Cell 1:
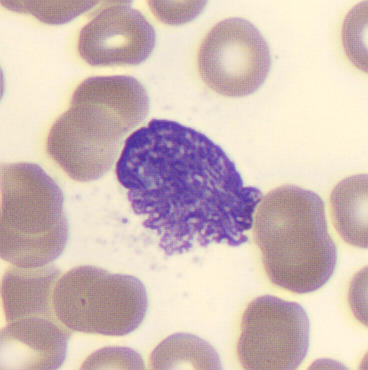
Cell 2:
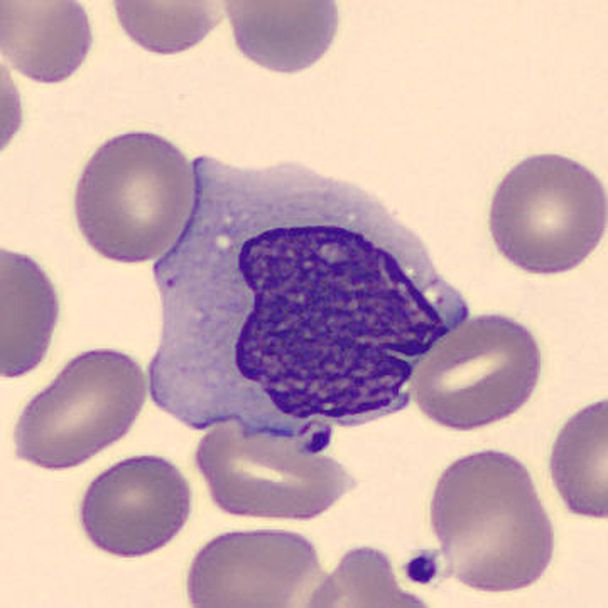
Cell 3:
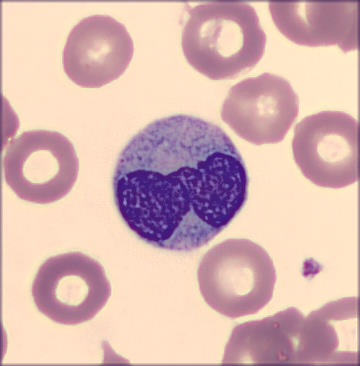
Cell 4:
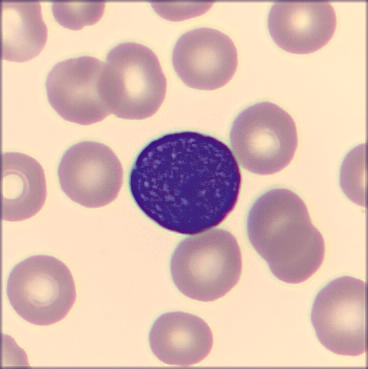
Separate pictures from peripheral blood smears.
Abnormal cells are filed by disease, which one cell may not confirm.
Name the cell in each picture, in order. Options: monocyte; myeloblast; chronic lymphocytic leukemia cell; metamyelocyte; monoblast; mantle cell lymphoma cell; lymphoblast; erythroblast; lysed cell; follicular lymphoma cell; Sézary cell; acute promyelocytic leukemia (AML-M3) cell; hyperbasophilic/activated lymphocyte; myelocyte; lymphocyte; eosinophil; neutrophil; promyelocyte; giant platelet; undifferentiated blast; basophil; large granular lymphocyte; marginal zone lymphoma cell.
Cell 1: lysed cell
Cell 2: monocyte
Cell 3: monocyte
Cell 4: lymphoblast